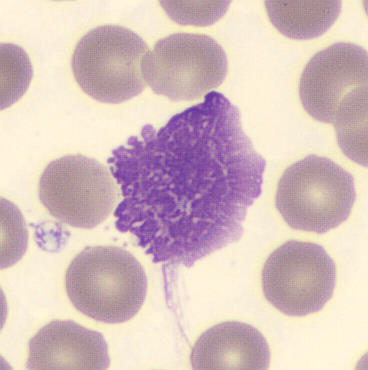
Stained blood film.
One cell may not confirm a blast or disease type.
Classified as a lysed cell.